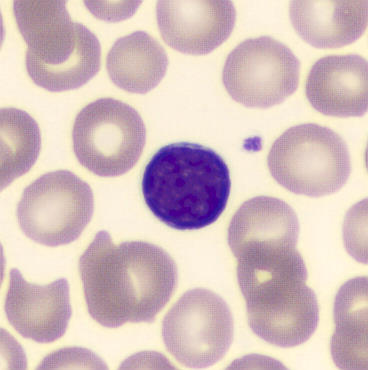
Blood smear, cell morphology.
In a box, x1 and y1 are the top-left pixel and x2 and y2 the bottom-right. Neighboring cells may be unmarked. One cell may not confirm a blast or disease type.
Marginal zone lymphoma cell: x1=140 y1=137 x2=232 y2=232